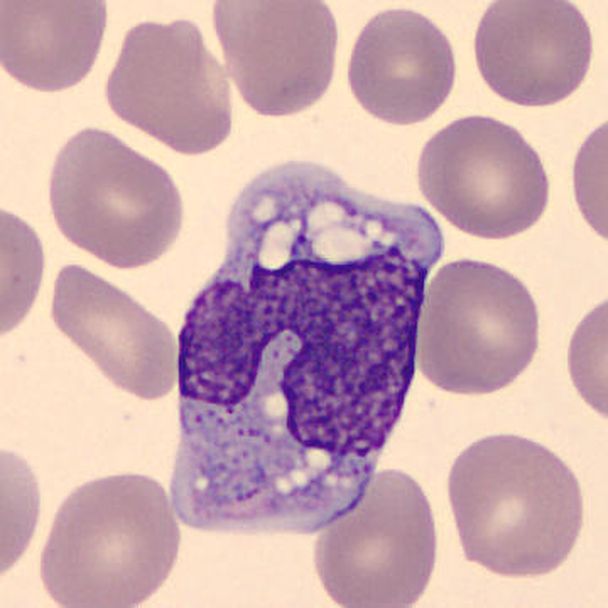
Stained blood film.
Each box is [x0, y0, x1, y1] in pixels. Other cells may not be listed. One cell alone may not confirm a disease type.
Monocyte: [174, 159, 442, 538]